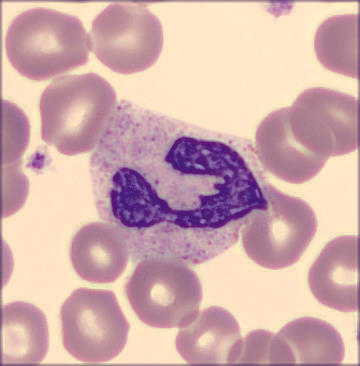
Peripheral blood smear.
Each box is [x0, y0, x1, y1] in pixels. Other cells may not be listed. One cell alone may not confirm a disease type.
Neutrophil: [89, 103, 266, 267]